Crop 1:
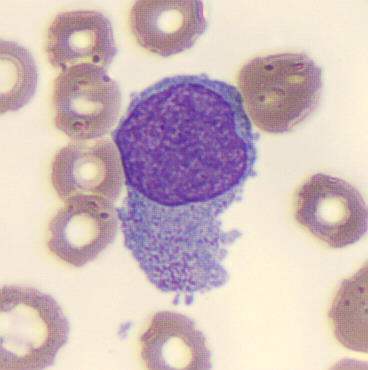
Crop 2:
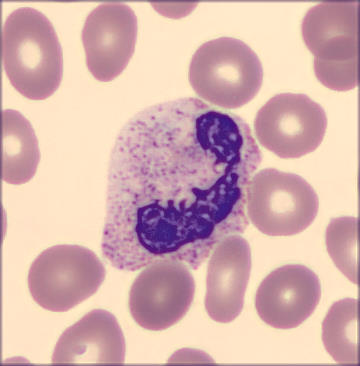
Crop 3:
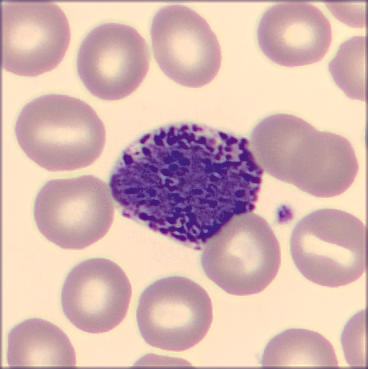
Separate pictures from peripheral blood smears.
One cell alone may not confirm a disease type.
Crop 1: monoblast
Crop 2: neutrophil
Crop 3: basophil